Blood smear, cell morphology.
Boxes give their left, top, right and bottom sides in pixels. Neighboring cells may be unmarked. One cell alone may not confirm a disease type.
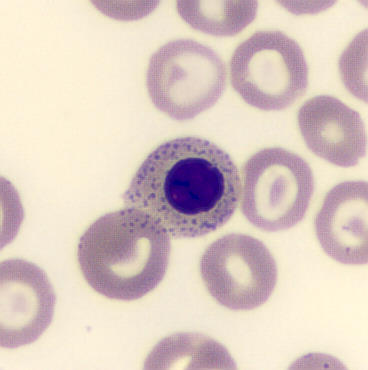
Erythroblast: left=124, top=135, right=242, bottom=240